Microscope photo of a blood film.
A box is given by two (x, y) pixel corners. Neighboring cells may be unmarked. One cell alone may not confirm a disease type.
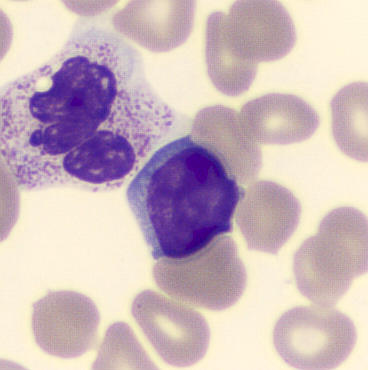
(1, 41)-(166, 173): neutrophil
(126, 135)-(242, 263): chronic lymphocytic leukemia cell